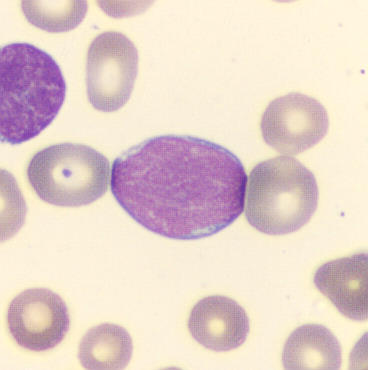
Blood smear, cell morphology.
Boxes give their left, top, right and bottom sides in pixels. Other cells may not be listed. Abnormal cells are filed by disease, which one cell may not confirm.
left=109, top=130, right=249, bottom=244: lymphoblast